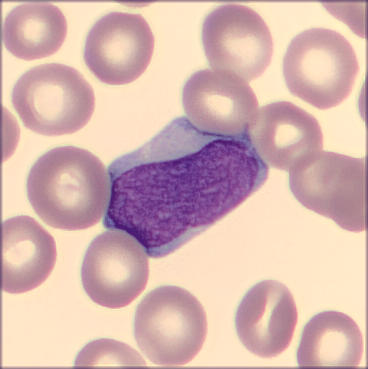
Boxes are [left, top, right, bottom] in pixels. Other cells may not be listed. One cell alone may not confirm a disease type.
Blood smear, cell morphology.
Undifferentiated blast: [101, 116, 269, 259]